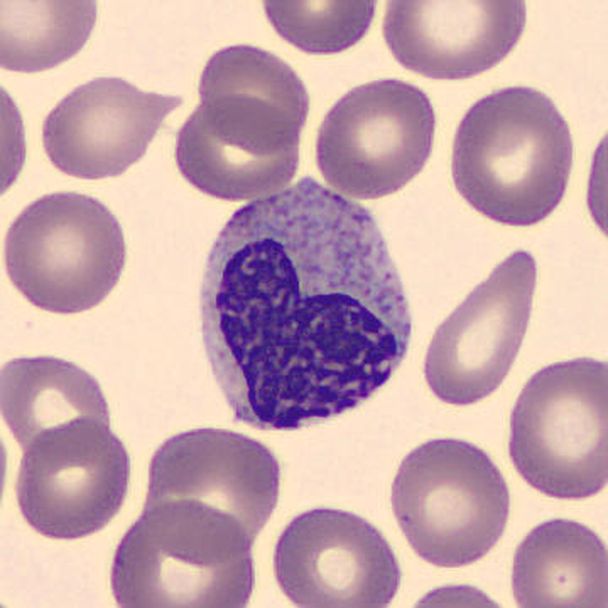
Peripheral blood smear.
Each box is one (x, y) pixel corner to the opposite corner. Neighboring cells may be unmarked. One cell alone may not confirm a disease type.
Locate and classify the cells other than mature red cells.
Metamyelocyte: (196, 179) to (418, 435)